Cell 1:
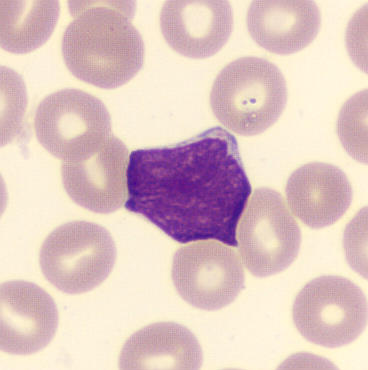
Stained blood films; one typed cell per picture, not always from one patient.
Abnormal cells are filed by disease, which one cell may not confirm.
Follicular lymphoma cell.
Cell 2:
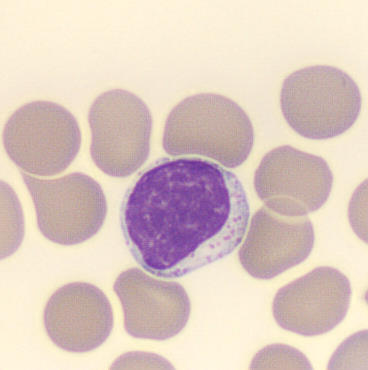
Large granular lymphocyte.
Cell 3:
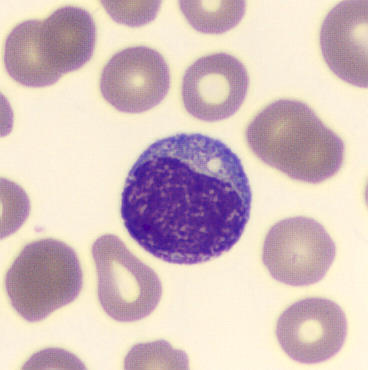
Myelocyte.